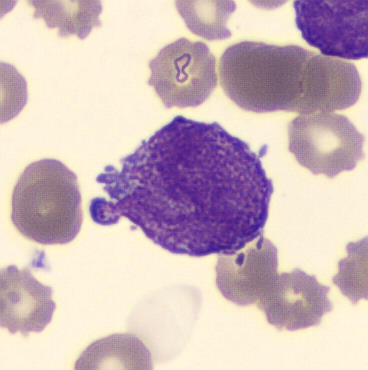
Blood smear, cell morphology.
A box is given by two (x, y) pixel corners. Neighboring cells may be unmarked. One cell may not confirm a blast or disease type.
(91, 113)-(273, 260): acute promyelocytic leukemia (AML-M3) cell